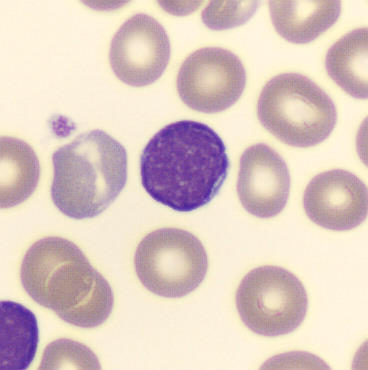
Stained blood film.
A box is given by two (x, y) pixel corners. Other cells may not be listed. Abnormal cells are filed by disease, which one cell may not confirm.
Follicular lymphoma cell: (136, 116)-(232, 214)